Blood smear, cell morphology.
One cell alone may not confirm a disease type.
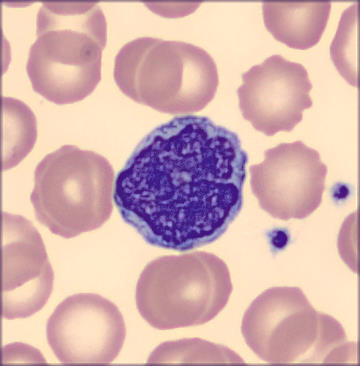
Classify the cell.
Follicular lymphoma cell.